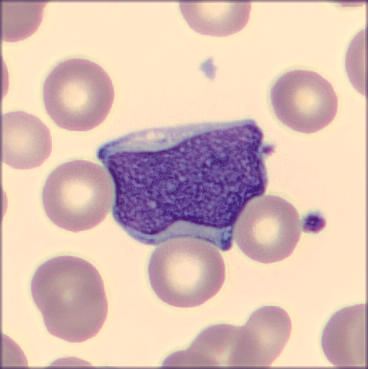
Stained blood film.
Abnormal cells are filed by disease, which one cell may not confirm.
The cell is a myeloblast.